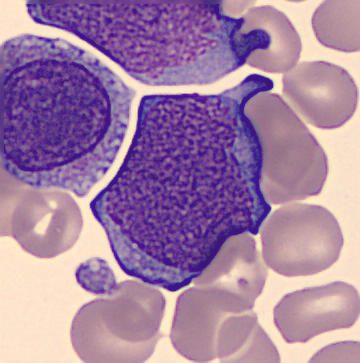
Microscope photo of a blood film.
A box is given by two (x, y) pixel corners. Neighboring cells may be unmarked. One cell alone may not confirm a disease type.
Large granular lymphocyte: (0, 34)-(130, 197)